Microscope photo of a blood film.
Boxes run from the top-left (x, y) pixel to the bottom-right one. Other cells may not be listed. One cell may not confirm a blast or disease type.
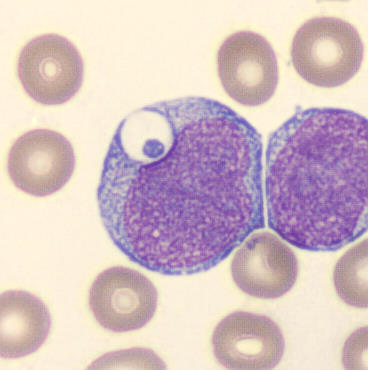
(94, 94) to (266, 279): monoblast
(256, 109) to (355, 273): monoblast